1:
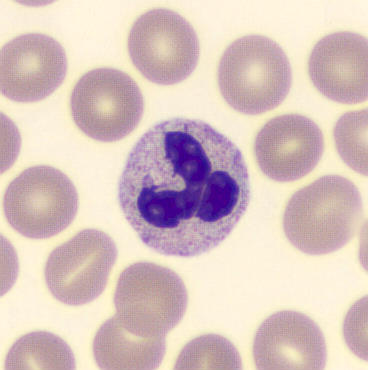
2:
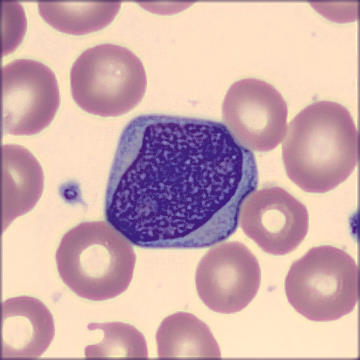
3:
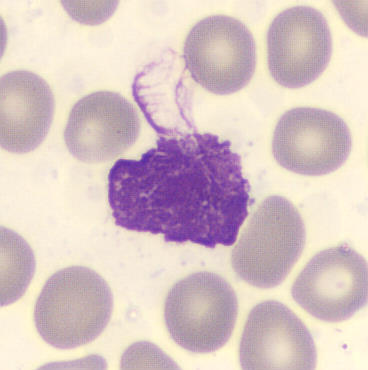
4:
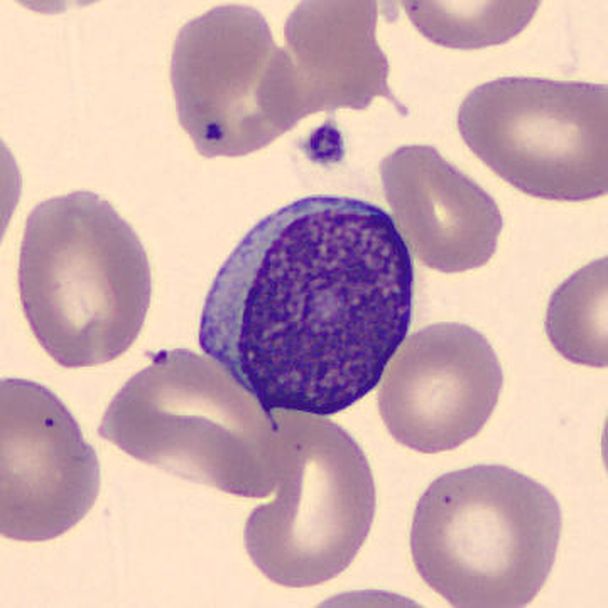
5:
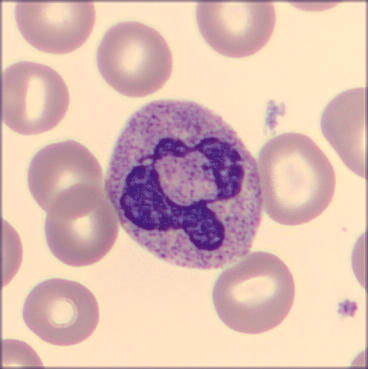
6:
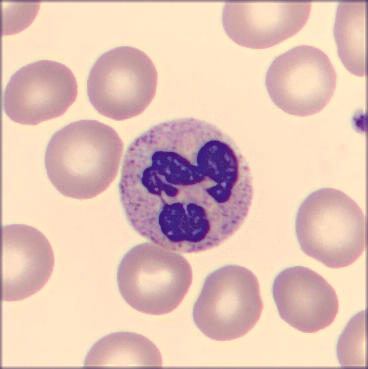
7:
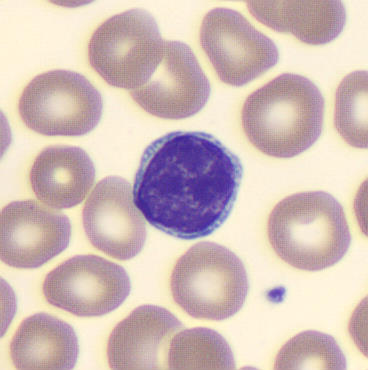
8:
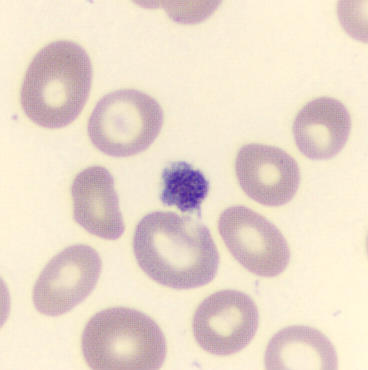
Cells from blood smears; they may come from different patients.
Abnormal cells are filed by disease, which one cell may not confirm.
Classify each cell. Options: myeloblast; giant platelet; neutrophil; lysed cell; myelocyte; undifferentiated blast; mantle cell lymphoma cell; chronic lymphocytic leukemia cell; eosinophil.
1: neutrophil
2: myeloblast
3: lysed cell
4: undifferentiated blast
5: neutrophil
6: neutrophil
7: chronic lymphocytic leukemia cell
8: giant platelet